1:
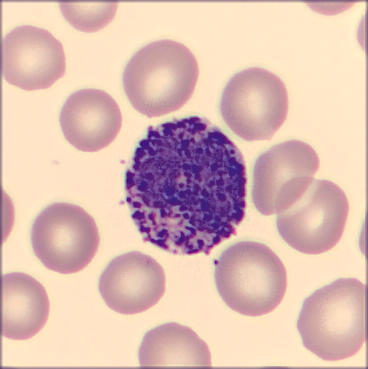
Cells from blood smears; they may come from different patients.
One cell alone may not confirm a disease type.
Basophil.
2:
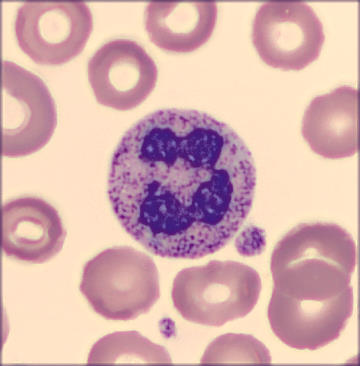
Neutrophil.
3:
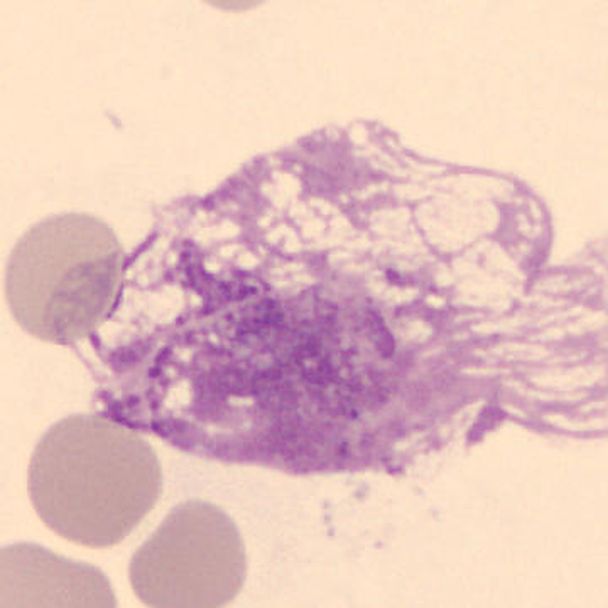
Lysed cell.
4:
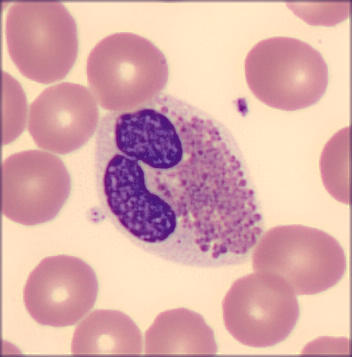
Eosinophil.
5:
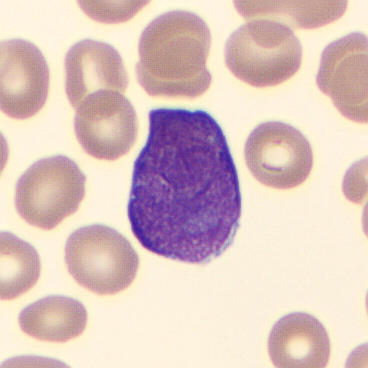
Acute promyelocytic leukemia (AML-M3) cell.
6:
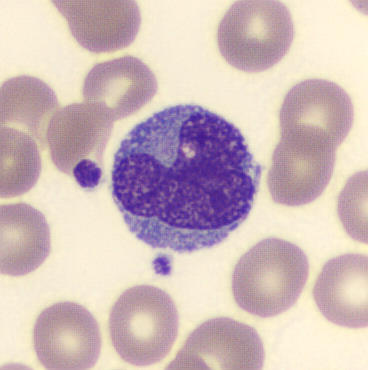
Monocyte.
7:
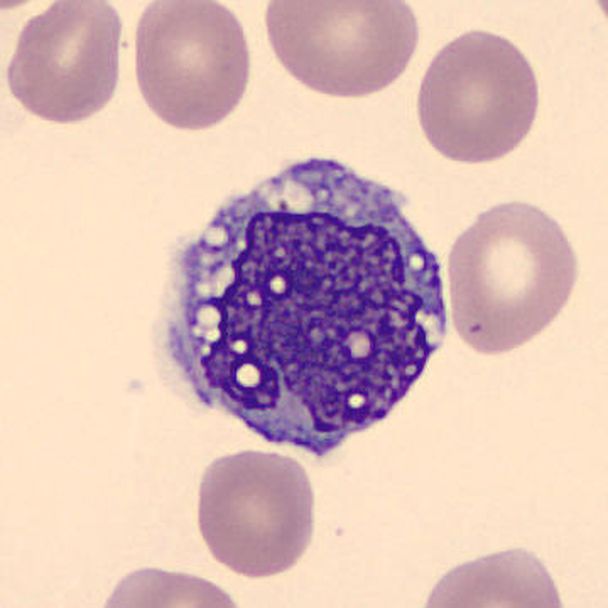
Monoblast.
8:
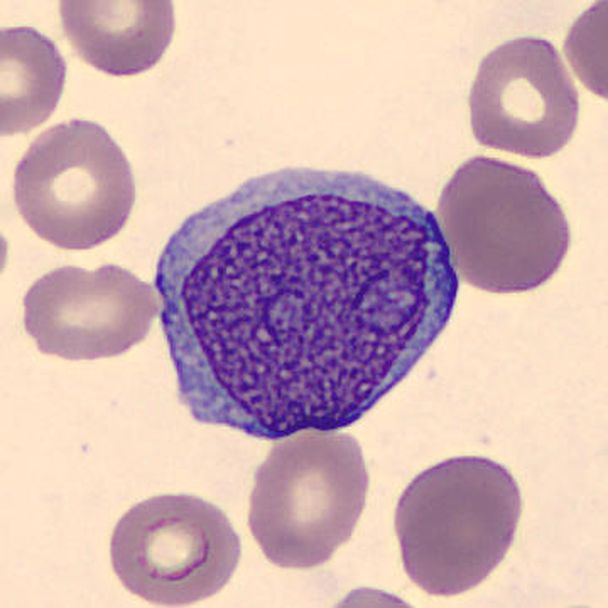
Myeloblast.